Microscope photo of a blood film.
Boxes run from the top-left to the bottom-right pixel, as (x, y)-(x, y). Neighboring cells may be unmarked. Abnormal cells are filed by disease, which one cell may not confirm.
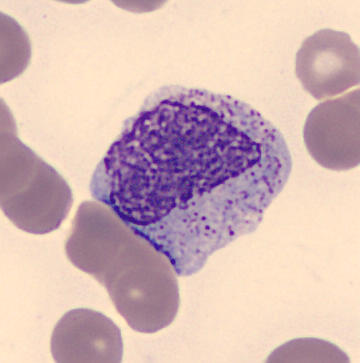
Promyelocyte: (90, 81)-(289, 277)